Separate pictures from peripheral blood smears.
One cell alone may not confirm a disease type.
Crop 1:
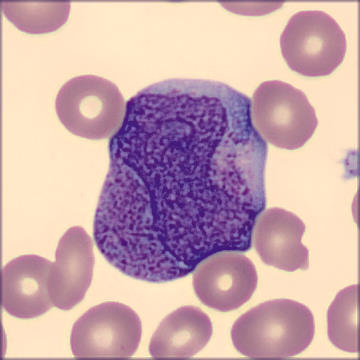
Acute promyelocytic leukemia (AML-M3) cell.
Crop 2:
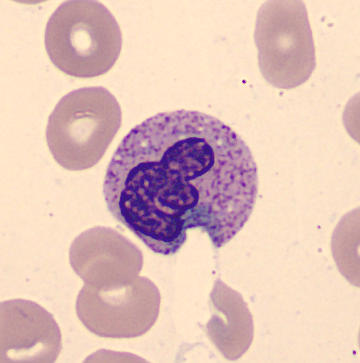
Metamyelocyte.
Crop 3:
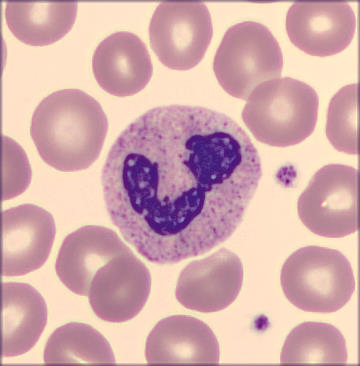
Neutrophil.
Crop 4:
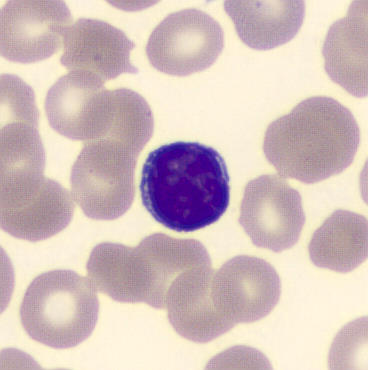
Chronic lymphocytic leukemia cell.
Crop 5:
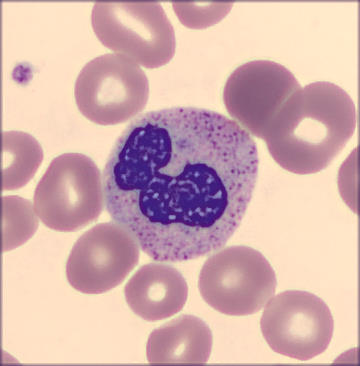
Neutrophil.
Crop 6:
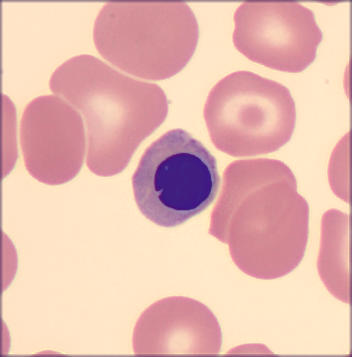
Erythroblast.